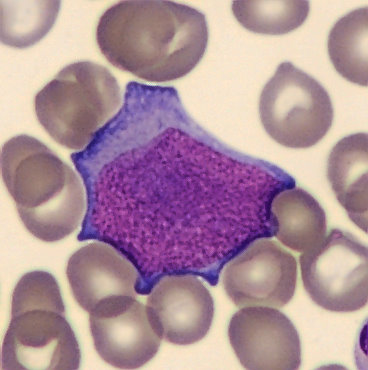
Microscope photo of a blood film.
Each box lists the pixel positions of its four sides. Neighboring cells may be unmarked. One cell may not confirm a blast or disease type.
Undifferentiated blast: left=74, top=80, right=293, bottom=292
Undifferentiated blast: left=353, top=305, right=368, bottom=367